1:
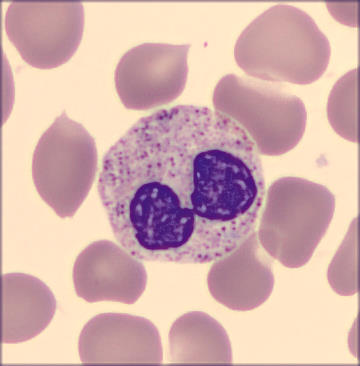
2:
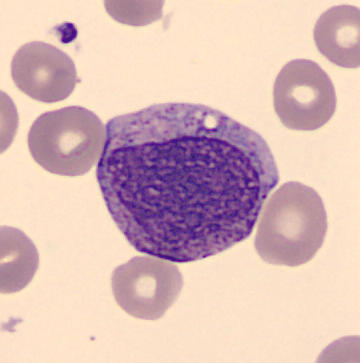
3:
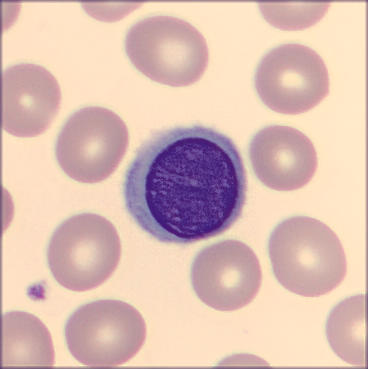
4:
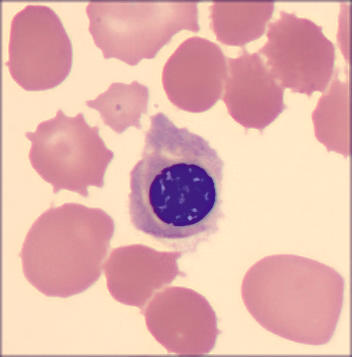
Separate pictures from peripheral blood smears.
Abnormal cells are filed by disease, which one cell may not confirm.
1: neutrophil
2: monocyte
3: lymphocyte
4: erythroblast